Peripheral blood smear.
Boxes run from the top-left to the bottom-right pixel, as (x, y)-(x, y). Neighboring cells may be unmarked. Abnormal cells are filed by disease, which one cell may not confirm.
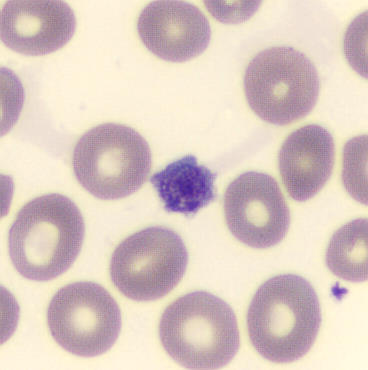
Giant platelet: (152, 155)-(217, 216)